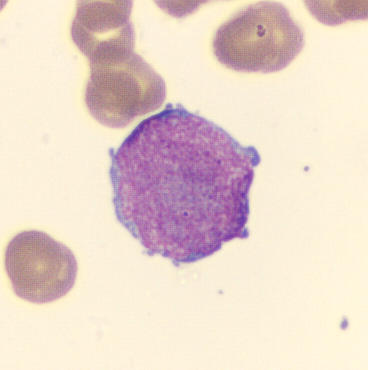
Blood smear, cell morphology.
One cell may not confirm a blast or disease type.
This is an acute promyelocytic leukemia (AML-M3) cell.